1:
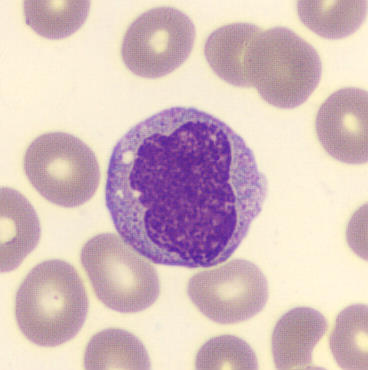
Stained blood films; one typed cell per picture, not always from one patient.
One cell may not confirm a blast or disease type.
Monocyte.
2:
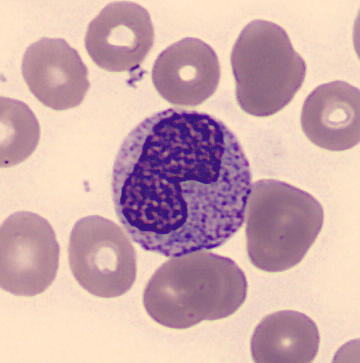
Metamyelocyte.